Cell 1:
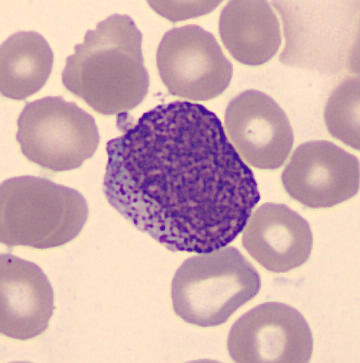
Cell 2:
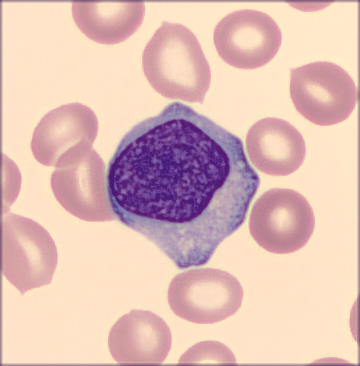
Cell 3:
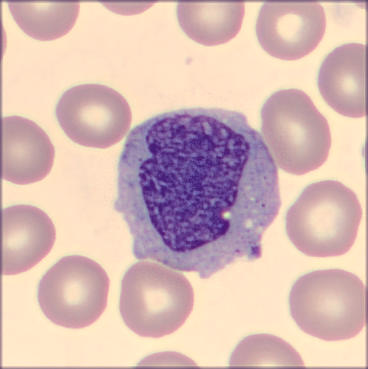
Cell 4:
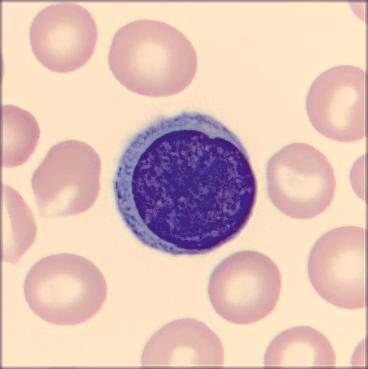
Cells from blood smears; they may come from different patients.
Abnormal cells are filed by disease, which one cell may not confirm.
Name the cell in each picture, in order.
Cell 1: promyelocyte
Cell 2: hyperbasophilic/activated lymphocyte
Cell 3: monocyte
Cell 4: Sézary cell